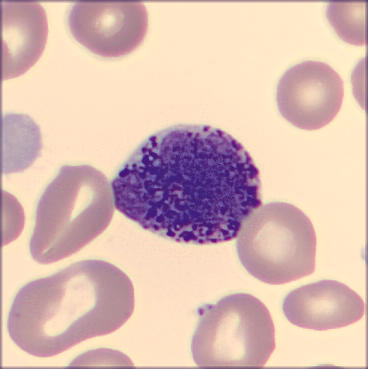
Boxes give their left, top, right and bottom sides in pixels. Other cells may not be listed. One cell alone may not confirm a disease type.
Stained blood film.
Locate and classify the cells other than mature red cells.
Basophil: left=109, top=122, right=263, bottom=247